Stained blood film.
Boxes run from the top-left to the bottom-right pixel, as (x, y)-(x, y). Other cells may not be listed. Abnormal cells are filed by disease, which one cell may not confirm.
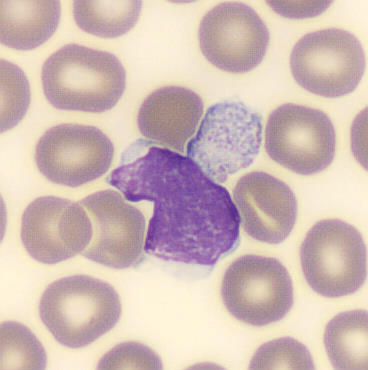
Large granular lymphocyte: (110, 138)-(243, 276)